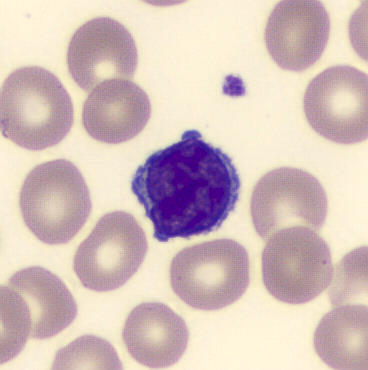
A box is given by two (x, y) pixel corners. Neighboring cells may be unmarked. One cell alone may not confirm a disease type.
Stained blood film.
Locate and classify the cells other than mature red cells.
Lymphocyte: (130, 128)-(243, 241)